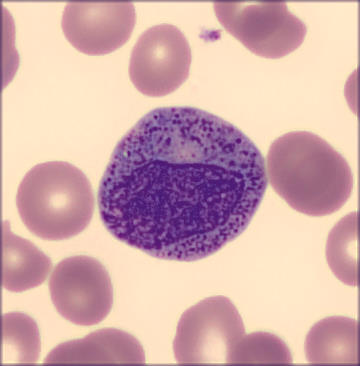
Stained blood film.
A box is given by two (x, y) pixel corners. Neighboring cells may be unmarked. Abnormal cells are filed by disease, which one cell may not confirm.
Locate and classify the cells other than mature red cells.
Promyelocyte: (95, 105)-(268, 264)